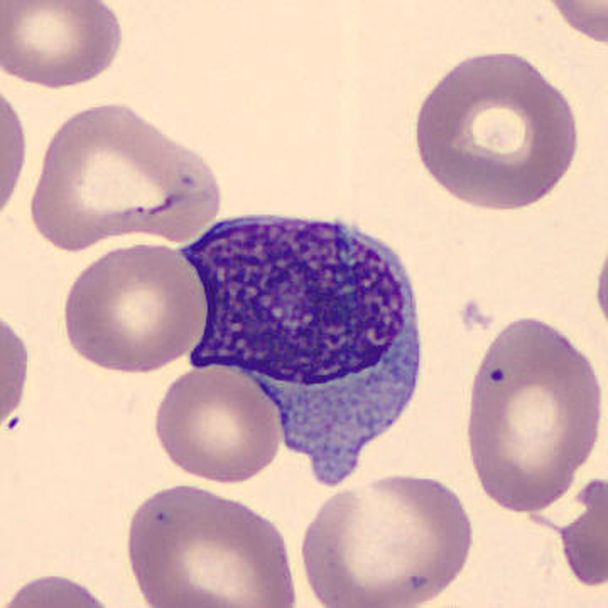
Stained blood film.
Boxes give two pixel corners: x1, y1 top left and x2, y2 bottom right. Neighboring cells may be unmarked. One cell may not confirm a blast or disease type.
x1=176 y1=207 x2=426 y2=485: myeloblast